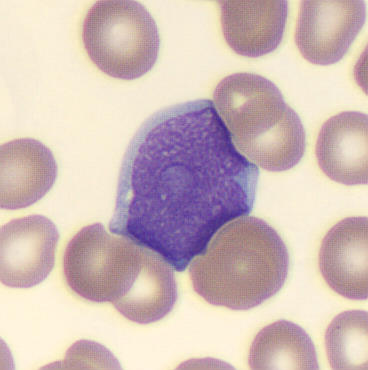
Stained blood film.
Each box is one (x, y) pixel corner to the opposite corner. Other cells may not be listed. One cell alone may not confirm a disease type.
Undifferentiated blast: (110, 95) to (260, 271)